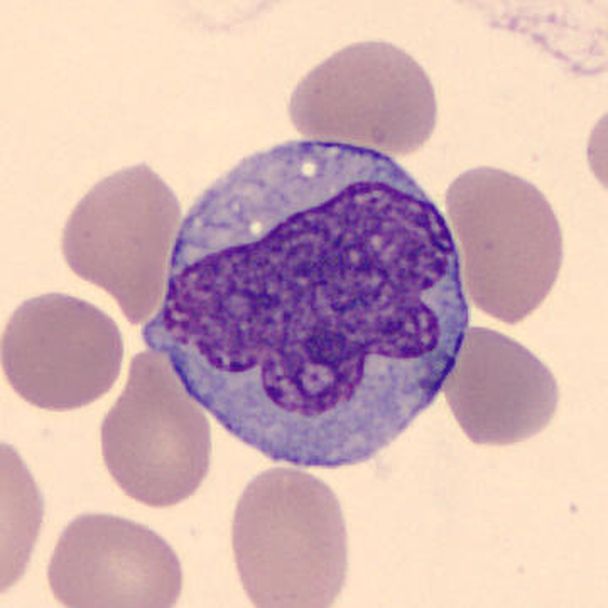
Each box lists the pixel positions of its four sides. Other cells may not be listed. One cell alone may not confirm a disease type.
Peripheral blood smear.
left=146, top=131, right=470, bottom=471: monoblast